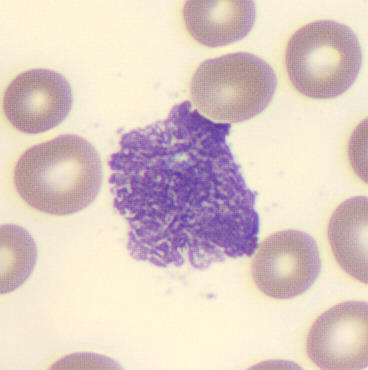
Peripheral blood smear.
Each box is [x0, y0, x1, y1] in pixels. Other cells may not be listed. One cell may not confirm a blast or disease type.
[102, 101, 263, 279]: lysed cell